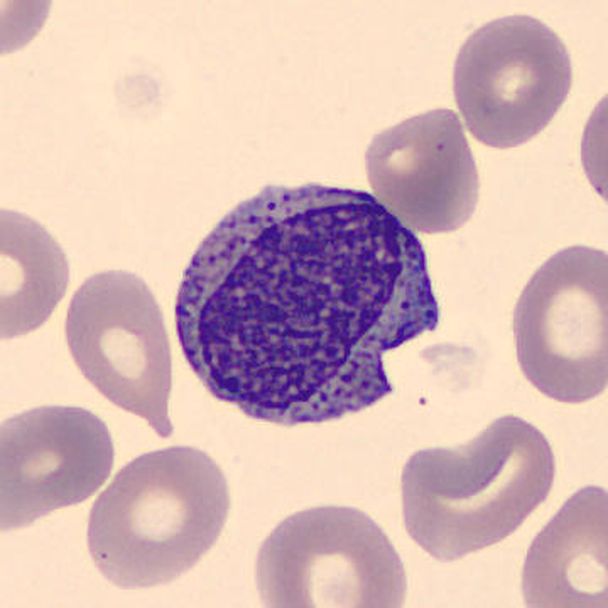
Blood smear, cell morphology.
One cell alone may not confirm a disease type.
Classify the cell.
This is a myelocyte.